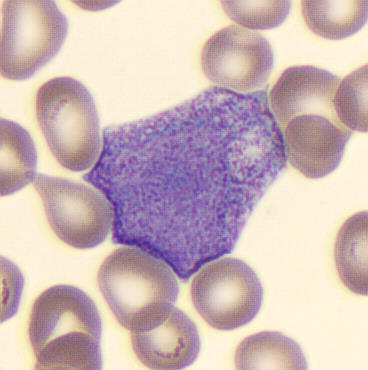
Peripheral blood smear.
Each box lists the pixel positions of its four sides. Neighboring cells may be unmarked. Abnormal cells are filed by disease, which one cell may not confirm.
Promyelocyte: left=82, top=83, right=294, bottom=281